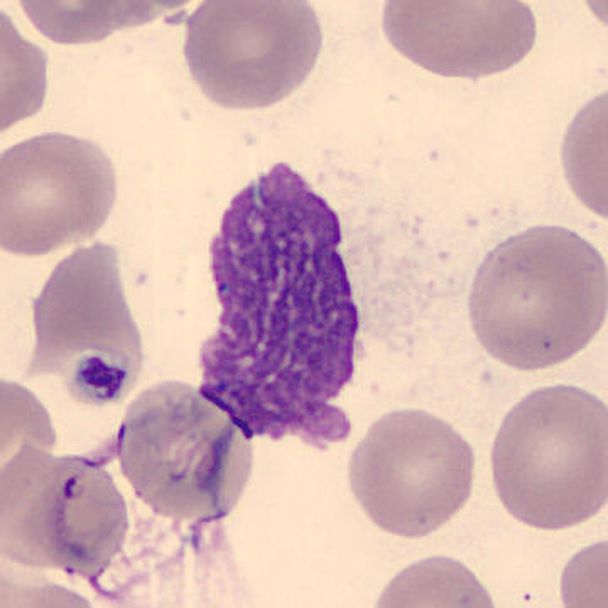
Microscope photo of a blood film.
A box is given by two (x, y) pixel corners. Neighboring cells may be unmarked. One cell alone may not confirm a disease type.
(197, 163)-(366, 447): lysed cell